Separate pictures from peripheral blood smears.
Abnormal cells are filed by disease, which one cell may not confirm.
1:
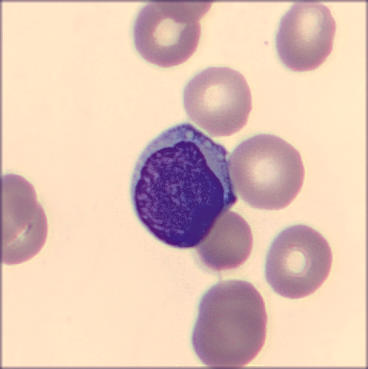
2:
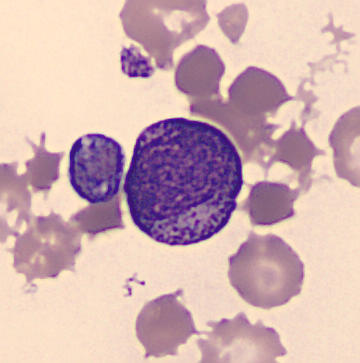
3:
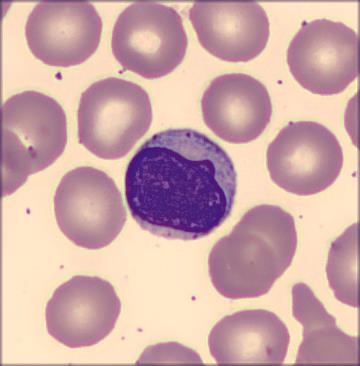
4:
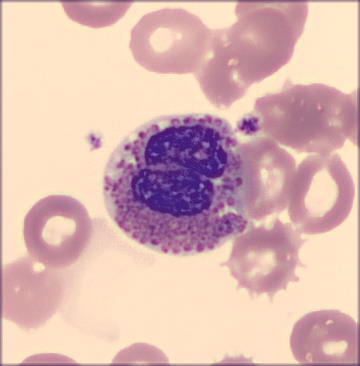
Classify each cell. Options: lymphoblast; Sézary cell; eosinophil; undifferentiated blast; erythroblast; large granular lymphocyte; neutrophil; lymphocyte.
1: lymphocyte
2: large granular lymphocyte
3: large granular lymphocyte
4: eosinophil